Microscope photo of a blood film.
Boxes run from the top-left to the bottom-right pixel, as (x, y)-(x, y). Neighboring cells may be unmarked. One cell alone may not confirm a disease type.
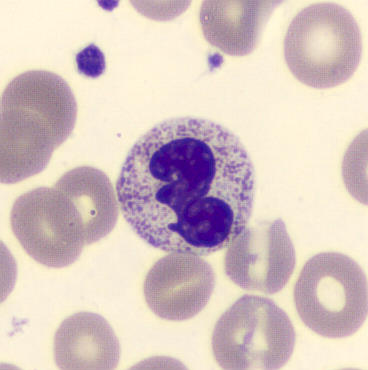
(114, 114)-(258, 259): neutrophil